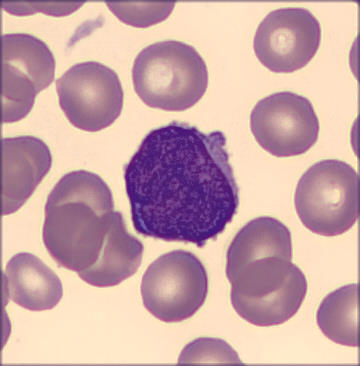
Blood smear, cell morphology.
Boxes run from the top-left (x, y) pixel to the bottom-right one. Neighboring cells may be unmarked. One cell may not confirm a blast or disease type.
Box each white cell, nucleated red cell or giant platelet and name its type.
Acute promyelocytic leukemia (AML-M3) cell: (123, 120) to (240, 245)